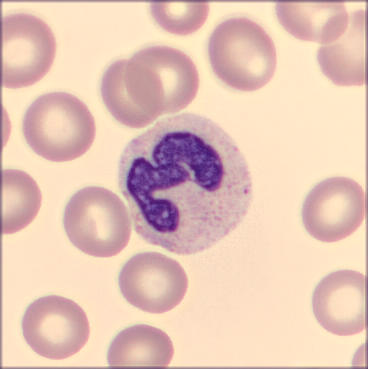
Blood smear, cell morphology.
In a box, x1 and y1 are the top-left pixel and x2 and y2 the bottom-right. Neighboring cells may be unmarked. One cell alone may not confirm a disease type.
x1=118 y1=113 x2=254 y2=257: neutrophil